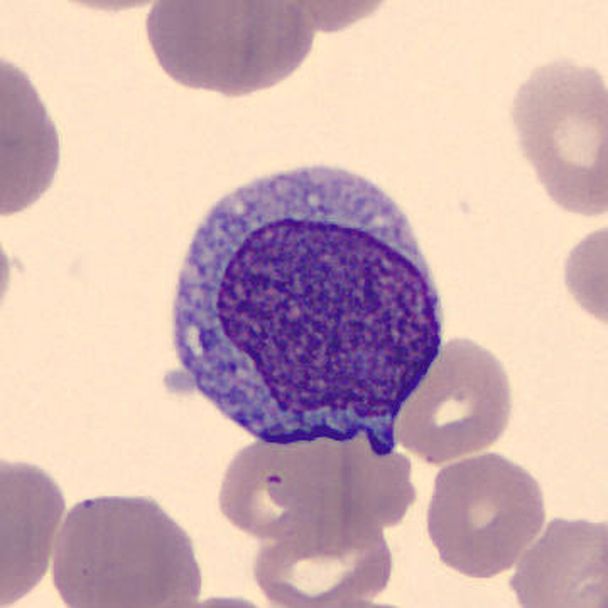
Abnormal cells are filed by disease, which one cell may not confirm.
Microscope photo of a blood film.
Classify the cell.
Myeloblast.